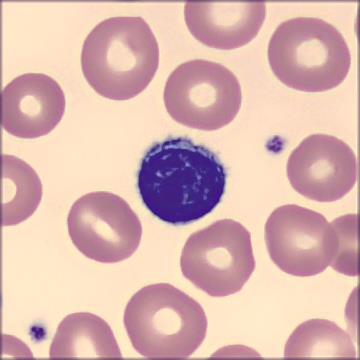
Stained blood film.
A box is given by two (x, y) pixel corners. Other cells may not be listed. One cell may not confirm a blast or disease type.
(135, 133)-(227, 225): chronic lymphocytic leukemia cell